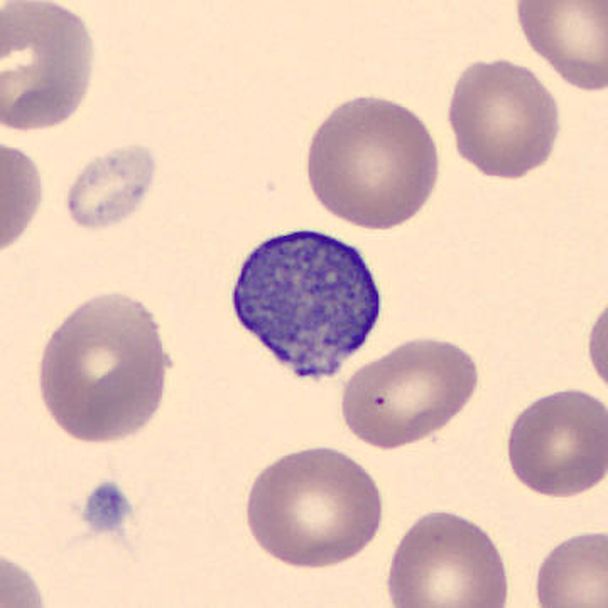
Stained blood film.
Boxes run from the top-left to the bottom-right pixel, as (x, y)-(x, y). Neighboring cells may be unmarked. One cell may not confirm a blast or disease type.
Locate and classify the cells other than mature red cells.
Giant platelet: (229, 228)-(385, 379)